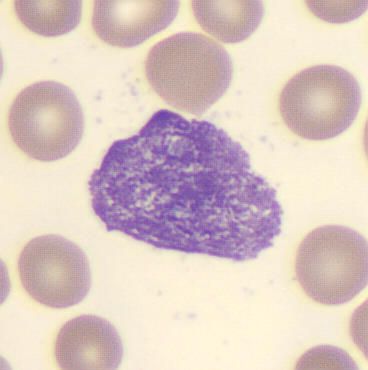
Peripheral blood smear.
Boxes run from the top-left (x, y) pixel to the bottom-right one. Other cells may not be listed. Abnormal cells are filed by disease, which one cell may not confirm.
(86, 102) to (286, 264): lysed cell